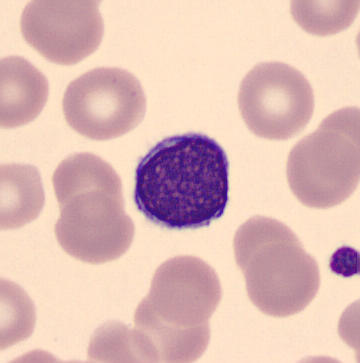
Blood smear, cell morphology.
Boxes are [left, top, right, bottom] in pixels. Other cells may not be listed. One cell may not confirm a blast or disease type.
Marginal zone lymphoma cell: [131, 130, 230, 231]